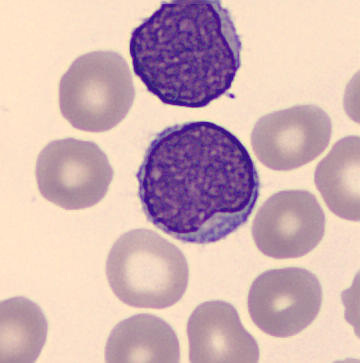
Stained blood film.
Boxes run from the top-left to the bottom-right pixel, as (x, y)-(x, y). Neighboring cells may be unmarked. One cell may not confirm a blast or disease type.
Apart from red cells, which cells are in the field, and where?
Mantle cell lymphoma cell: (128, 0)-(241, 108)
Mantle cell lymphoma cell: (136, 118)-(258, 246)